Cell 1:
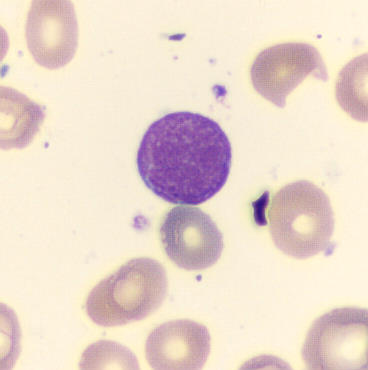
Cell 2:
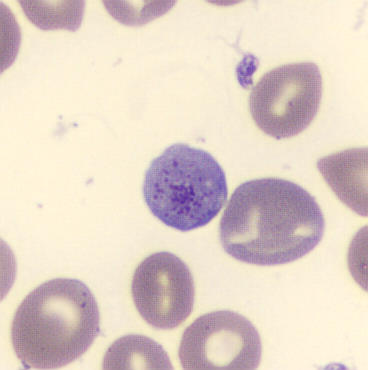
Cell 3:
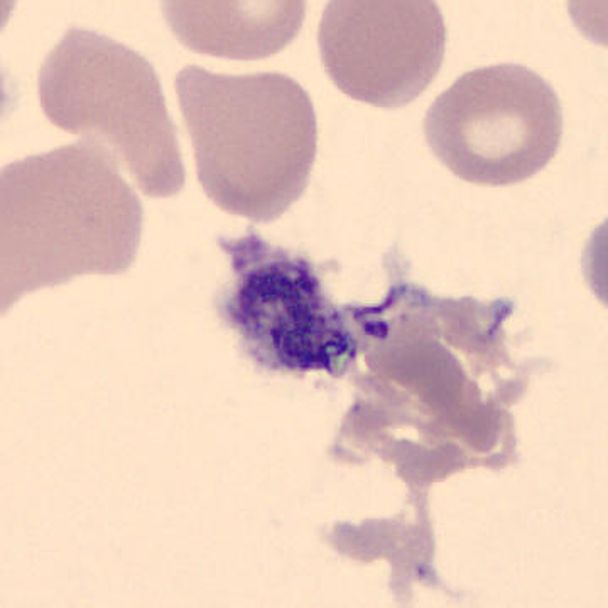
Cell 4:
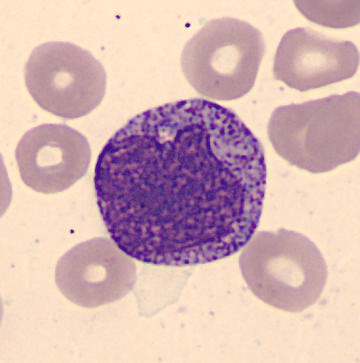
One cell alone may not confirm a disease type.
Stained blood films; one typed cell per picture, not always from one patient.
Cell 1: lymphoblast
Cell 2: giant platelet
Cell 3: giant platelet
Cell 4: promyelocyte